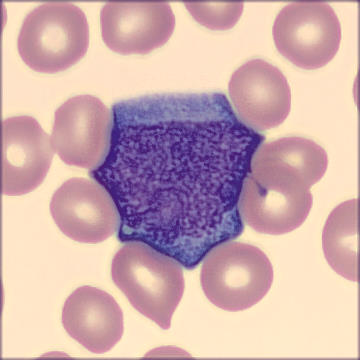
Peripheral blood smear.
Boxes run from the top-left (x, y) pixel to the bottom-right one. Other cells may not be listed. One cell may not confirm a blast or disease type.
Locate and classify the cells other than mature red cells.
Undifferentiated blast: (90, 88) to (262, 270)